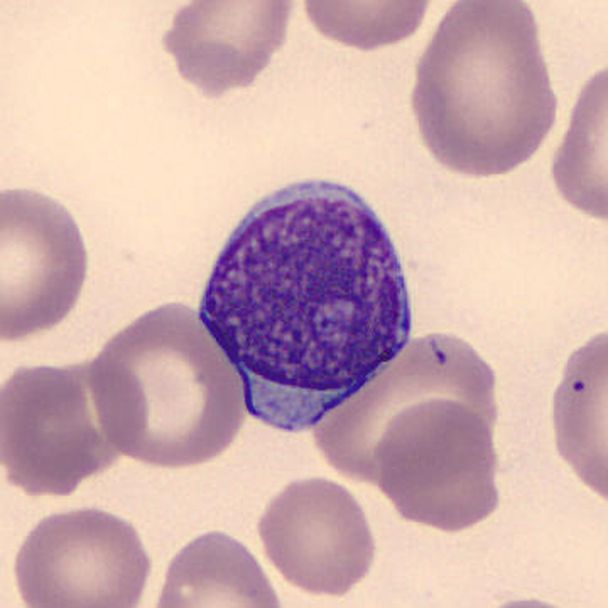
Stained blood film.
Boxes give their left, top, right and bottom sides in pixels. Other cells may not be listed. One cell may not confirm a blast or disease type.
left=198, top=175, right=415, bottom=429: myeloblast